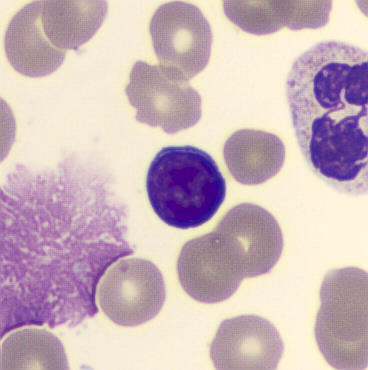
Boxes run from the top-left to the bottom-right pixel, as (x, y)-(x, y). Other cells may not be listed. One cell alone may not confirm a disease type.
Peripheral blood smear.
Lysed cell: (0, 161)-(133, 359)
Chronic lymphocytic leukemia cell: (144, 143)-(226, 229)